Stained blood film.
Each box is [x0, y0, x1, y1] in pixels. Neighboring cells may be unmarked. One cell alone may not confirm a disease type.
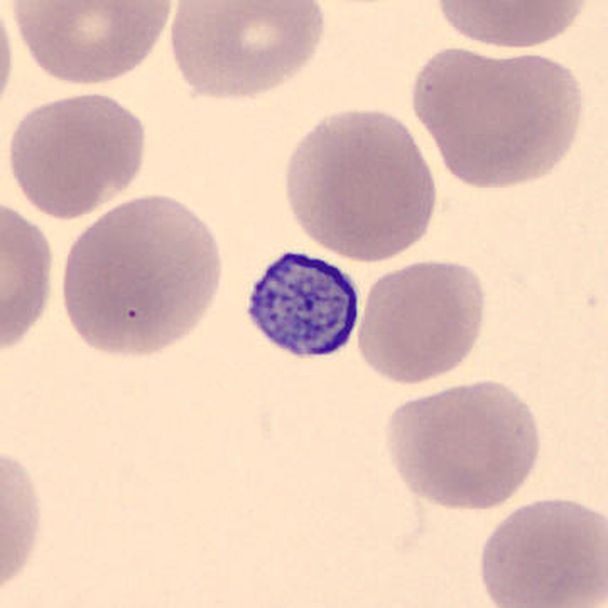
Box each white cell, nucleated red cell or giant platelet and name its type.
Giant platelet: [242, 244, 370, 360]